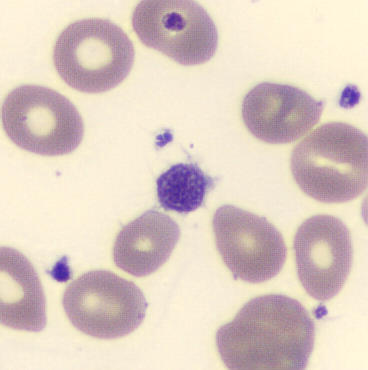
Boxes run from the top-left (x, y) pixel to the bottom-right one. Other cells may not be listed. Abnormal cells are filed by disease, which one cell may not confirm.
Stained blood film.
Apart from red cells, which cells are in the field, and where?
Giant platelet: (139, 147) to (219, 224)